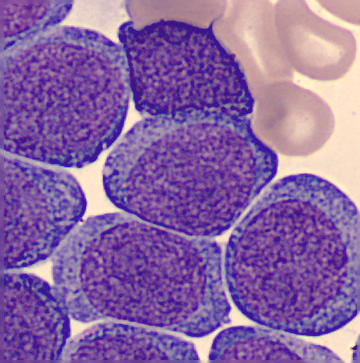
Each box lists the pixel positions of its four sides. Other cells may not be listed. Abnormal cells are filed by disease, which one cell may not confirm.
Blood smear, cell morphology.
Monoblast: left=0, top=5, right=129, bottom=171
Monoblast: left=51, top=205, right=226, bottom=328
Monoblast: left=101, top=110, right=234, bottom=221
Monoblast: left=117, top=11, right=243, bottom=122
Monoblast: left=221, top=172, right=359, bottom=357
5 cells are marked: monoblast (5).